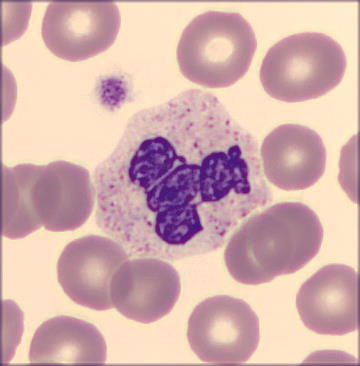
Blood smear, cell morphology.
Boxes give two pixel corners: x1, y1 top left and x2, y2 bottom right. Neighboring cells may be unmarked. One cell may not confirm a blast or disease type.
Neutrophil: x1=92 y1=88 x2=268 y2=262